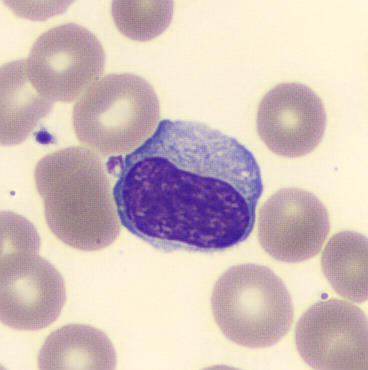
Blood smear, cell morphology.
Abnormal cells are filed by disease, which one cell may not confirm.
Hyperbasophilic/activated lymphocyte.